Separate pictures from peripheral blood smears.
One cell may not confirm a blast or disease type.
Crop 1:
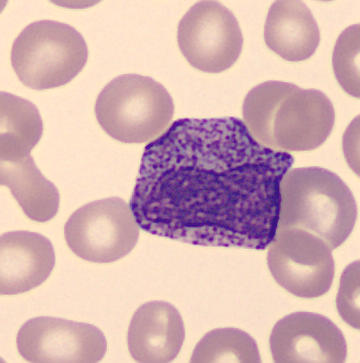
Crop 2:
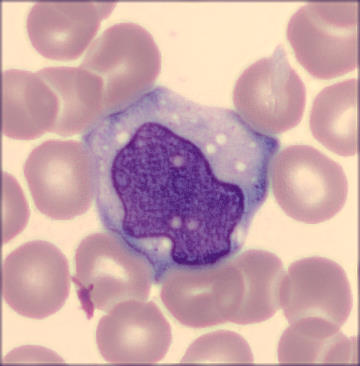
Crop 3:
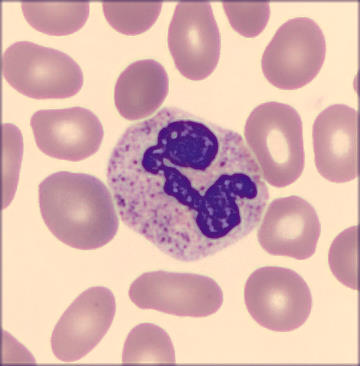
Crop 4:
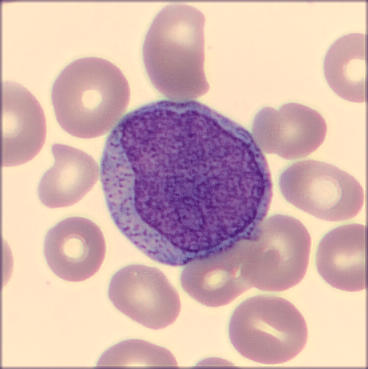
Crop 1: myelocyte
Crop 2: monocyte
Crop 3: neutrophil
Crop 4: myeloblast